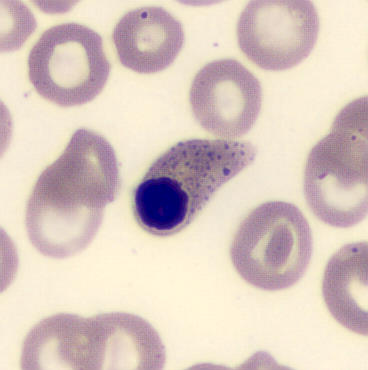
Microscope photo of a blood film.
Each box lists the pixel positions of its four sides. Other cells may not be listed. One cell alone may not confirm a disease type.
Erythroblast: left=131, top=135, right=255, bottom=239